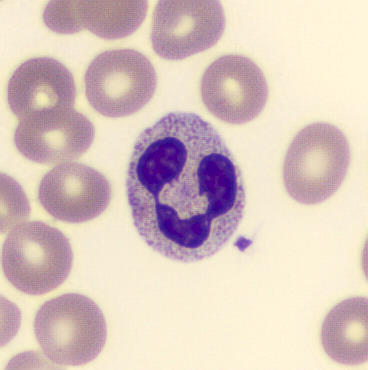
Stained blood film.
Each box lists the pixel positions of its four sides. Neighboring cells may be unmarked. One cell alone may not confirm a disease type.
left=124, top=109, right=249, bottom=265: neutrophil